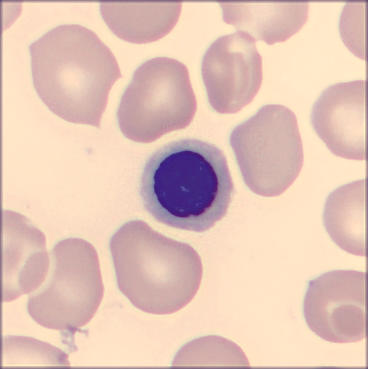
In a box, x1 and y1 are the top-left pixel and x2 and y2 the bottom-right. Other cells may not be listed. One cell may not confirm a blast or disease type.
Stained blood film.
Erythroblast: x1=140 y1=136 x2=233 y2=233